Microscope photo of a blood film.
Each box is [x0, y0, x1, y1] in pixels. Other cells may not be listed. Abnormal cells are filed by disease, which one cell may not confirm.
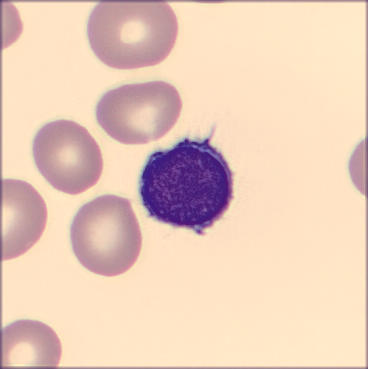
[137, 135, 233, 233]: chronic lymphocytic leukemia cell